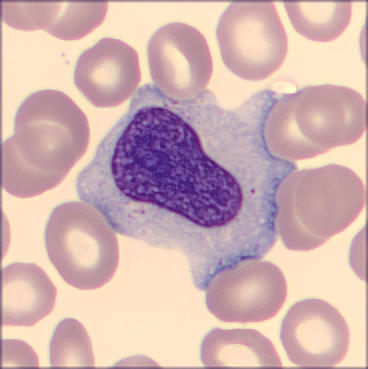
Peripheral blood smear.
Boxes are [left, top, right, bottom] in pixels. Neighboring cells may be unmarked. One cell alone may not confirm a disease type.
Hyperbasophilic/activated lymphocyte: [79, 84, 288, 291]